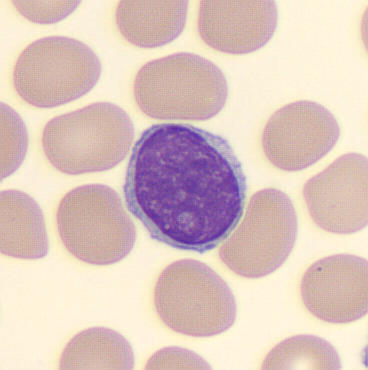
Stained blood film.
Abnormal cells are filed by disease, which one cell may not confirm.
Cell type: mantle cell lymphoma cell.